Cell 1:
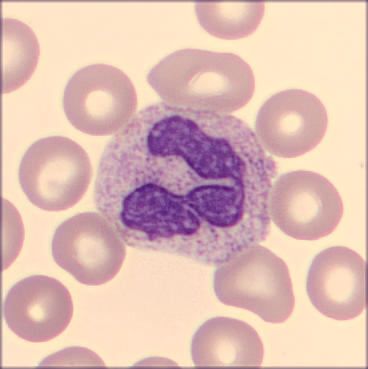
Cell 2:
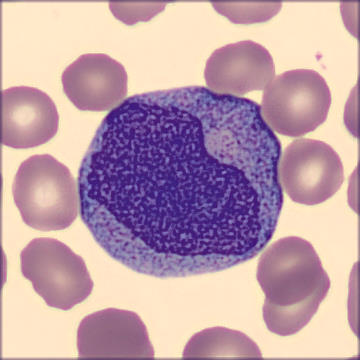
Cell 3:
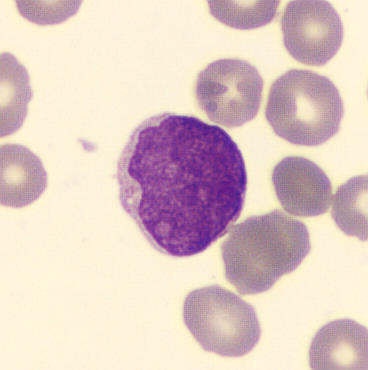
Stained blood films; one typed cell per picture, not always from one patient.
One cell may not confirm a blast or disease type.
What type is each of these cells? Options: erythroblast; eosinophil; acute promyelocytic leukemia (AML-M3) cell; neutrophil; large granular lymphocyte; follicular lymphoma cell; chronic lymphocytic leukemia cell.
Cell 1: neutrophil
Cell 2: acute promyelocytic leukemia (AML-M3) cell
Cell 3: acute promyelocytic leukemia (AML-M3) cell